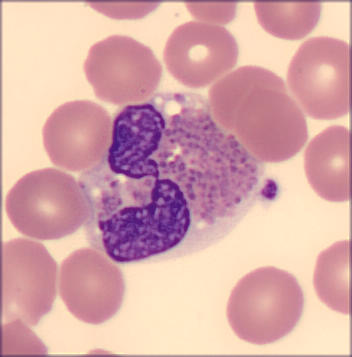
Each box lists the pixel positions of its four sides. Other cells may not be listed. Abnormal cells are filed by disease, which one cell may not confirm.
Stained blood film.
Eosinophil: left=80, top=87, right=261, bottom=266